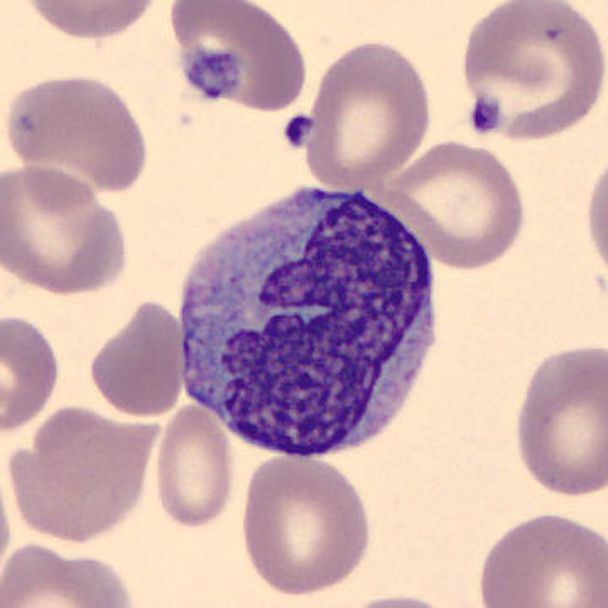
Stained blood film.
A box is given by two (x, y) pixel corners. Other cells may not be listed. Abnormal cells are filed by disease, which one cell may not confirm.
(177, 185)-(441, 460): monocyte